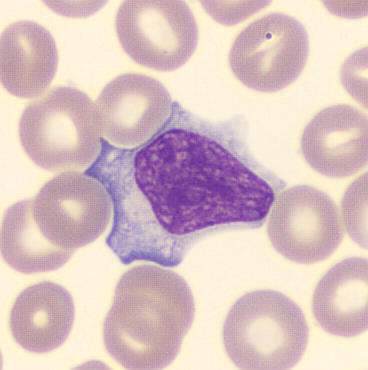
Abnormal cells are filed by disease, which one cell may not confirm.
Peripheral blood smear.
Classified as a hyperbasophilic/activated lymphocyte.